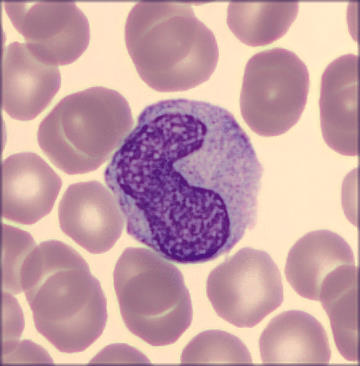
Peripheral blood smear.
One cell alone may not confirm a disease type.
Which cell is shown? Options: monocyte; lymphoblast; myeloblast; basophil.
Monocyte.